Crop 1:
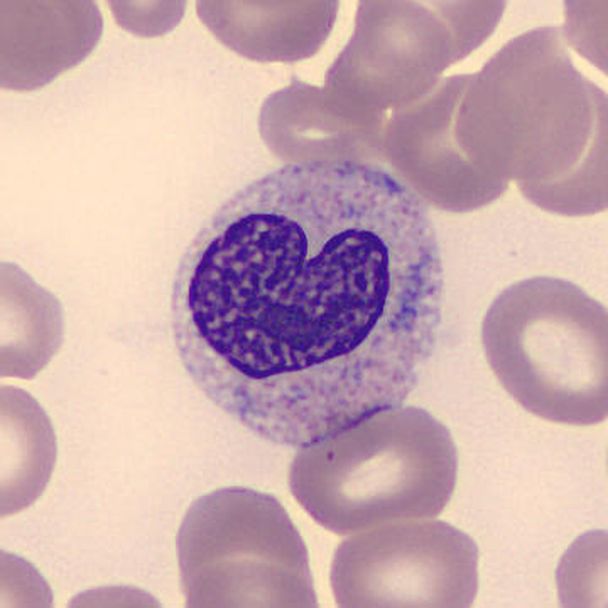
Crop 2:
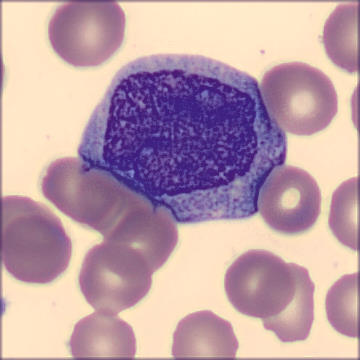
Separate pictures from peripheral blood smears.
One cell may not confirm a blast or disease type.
Crop 1: metamyelocyte
Crop 2: acute promyelocytic leukemia (AML-M3) cell